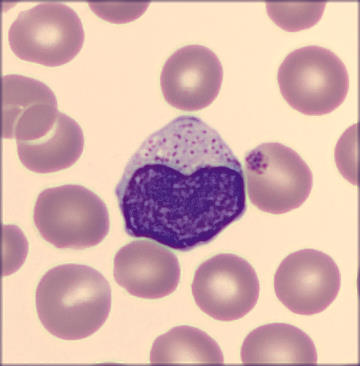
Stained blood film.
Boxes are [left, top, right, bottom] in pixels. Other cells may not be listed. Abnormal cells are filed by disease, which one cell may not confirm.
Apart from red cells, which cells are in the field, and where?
Large granular lymphocyte: [114, 116, 248, 253]